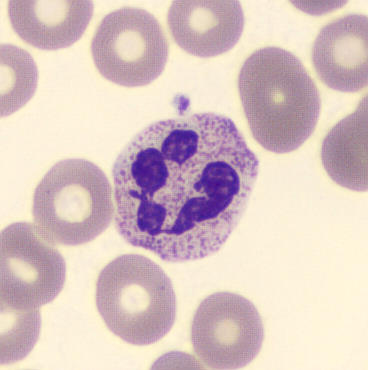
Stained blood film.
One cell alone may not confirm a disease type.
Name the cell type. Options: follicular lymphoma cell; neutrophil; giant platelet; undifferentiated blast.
The cell is a neutrophil.